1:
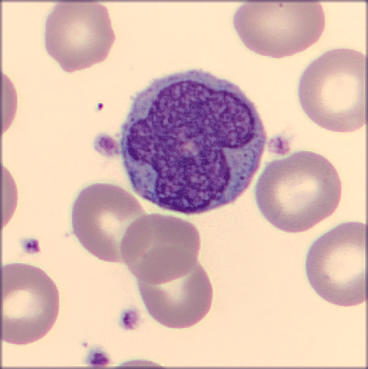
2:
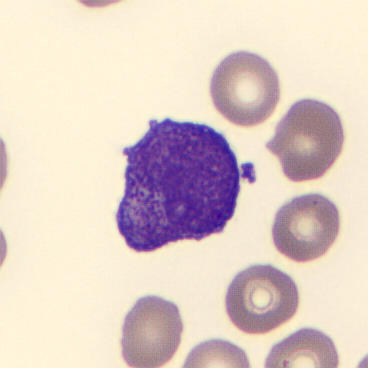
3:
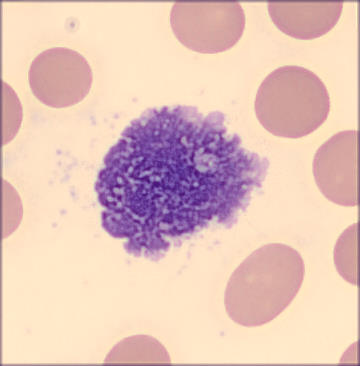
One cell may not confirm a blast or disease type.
Cells from blood smears; they may come from different patients.
1: monocyte
2: acute promyelocytic leukemia (AML-M3) cell
3: lysed cell